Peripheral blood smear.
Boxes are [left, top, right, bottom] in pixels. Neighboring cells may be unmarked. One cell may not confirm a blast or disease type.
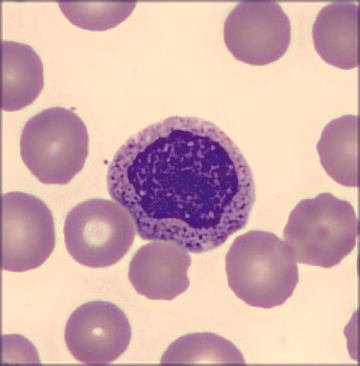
[106, 114, 256, 255]: myelocyte